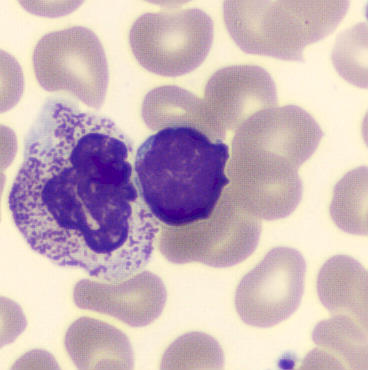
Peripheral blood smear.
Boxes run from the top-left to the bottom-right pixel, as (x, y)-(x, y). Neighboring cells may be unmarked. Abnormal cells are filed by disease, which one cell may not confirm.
Neutrophil: (20, 92)-(129, 268)
Chronic lymphocytic leukemia cell: (132, 119)-(231, 230)